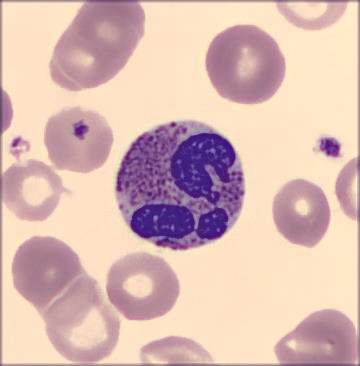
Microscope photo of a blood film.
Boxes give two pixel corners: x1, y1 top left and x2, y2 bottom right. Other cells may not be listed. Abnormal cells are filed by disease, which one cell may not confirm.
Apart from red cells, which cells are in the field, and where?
Eosinophil: x1=112 y1=117 x2=248 y2=253